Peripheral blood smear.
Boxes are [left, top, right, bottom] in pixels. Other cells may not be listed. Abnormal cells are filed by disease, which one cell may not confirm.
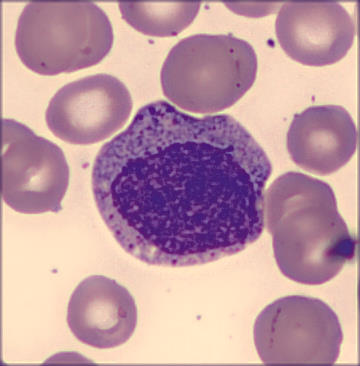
Myelocyte: [89, 99, 272, 269]